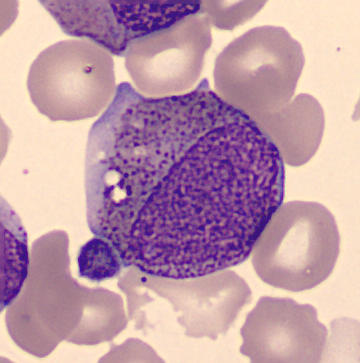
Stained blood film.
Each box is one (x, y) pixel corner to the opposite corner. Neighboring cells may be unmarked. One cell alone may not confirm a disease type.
(85, 79) to (283, 282): promyelocyte